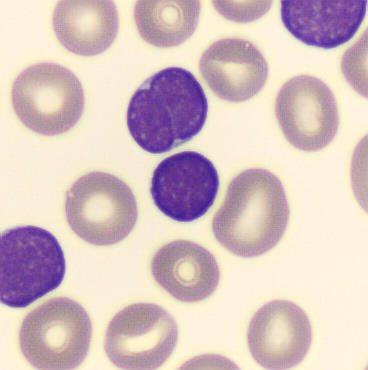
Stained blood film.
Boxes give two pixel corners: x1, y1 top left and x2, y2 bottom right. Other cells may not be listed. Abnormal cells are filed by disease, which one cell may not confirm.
Follicular lymphoma cell: x1=124 y1=64 x2=208 y2=154
Follicular lymphoma cell: x1=148 y1=150 x2=223 y2=222